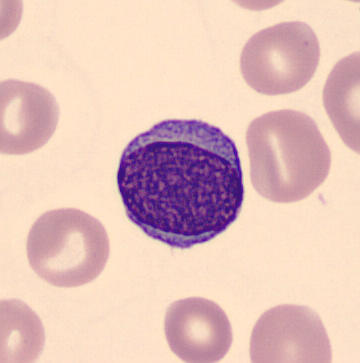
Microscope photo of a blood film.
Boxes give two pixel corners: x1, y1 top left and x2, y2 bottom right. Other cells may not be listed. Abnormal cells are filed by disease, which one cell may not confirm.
Marginal zone lymphoma cell: x1=114 y1=116 x2=246 y2=250